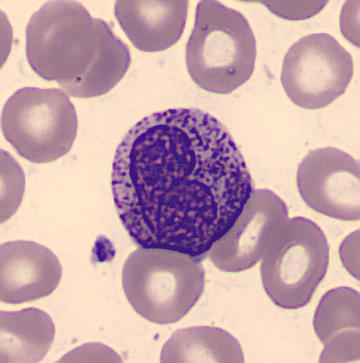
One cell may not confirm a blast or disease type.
Microscope photo of a blood film.
Metamyelocyte.